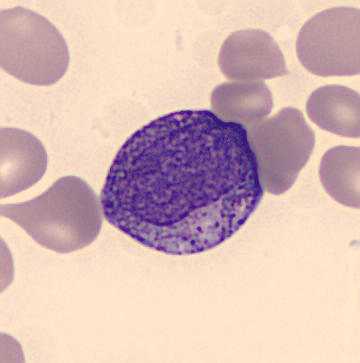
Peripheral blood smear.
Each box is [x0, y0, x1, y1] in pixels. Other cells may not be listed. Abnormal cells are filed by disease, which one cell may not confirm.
[100, 105, 265, 256]: promyelocyte